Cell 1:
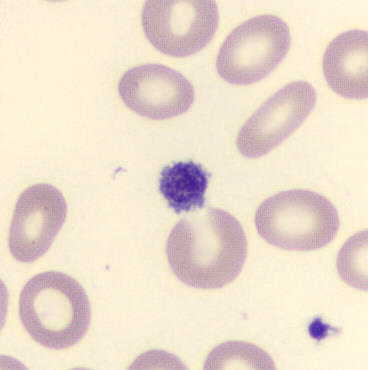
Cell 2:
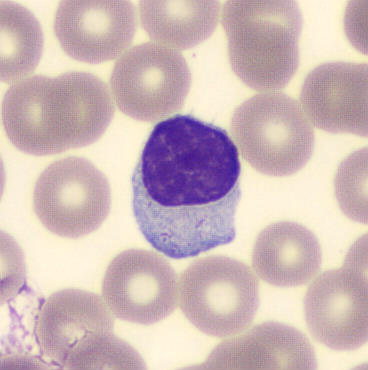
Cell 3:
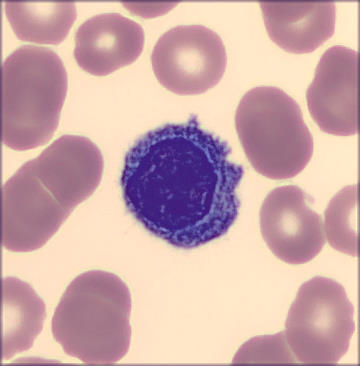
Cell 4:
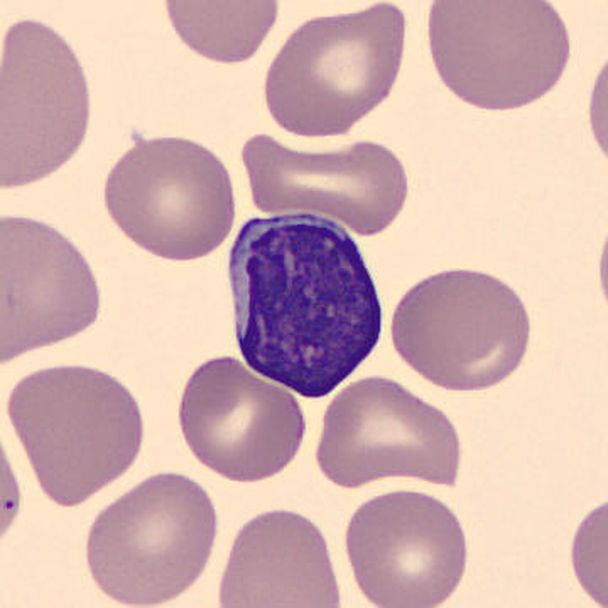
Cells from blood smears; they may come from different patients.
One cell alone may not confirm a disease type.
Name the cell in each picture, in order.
Cell 1: giant platelet
Cell 2: hyperbasophilic/activated lymphocyte
Cell 3: hyperbasophilic/activated lymphocyte
Cell 4: chronic lymphocytic leukemia cell